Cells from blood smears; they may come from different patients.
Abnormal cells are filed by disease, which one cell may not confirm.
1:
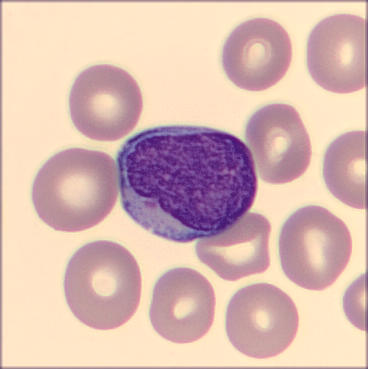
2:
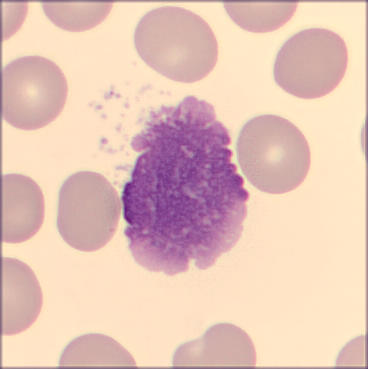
1: myeloblast
2: lysed cell